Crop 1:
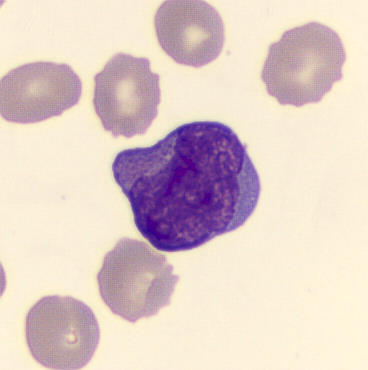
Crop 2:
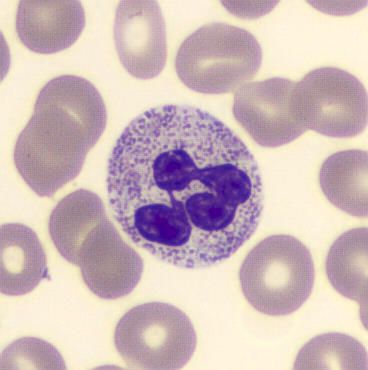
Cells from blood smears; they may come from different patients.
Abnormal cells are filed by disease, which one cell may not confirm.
Crop 1: acute promyelocytic leukemia (AML-M3) cell
Crop 2: neutrophil